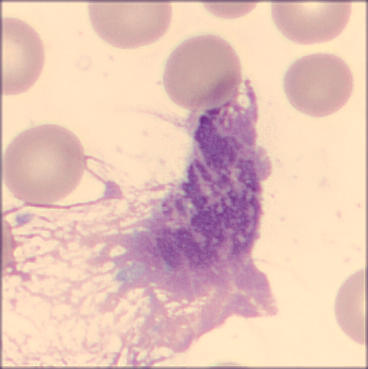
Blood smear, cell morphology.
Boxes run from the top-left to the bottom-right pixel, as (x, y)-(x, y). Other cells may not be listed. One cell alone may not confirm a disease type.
Lysed cell: (118, 78)-(278, 336)